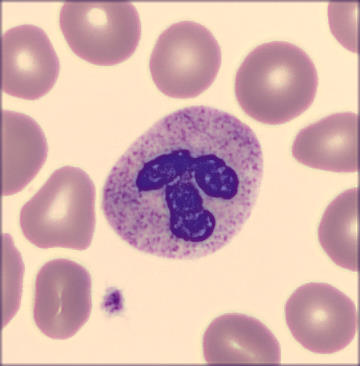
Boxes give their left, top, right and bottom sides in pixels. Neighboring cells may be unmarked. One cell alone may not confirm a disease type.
Peripheral blood smear.
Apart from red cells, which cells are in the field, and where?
Neutrophil: left=101, top=103, right=264, bottom=261